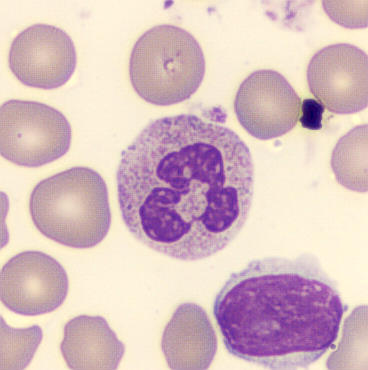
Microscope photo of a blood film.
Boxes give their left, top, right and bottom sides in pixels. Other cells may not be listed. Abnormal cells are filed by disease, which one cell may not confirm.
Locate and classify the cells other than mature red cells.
Neutrophil: left=113, top=104, right=257, bottom=263
Lymphocyte: left=212, top=251, right=345, bottom=369